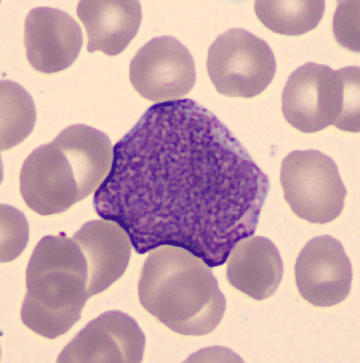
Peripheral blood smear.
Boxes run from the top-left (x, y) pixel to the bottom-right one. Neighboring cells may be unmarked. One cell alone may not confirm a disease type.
Myeloblast: (91, 97) to (269, 269)